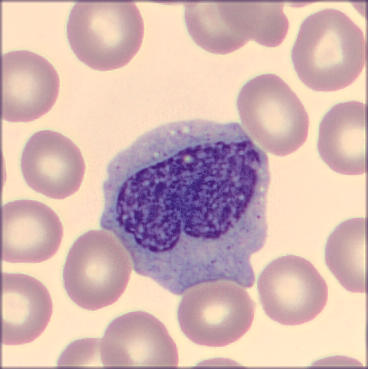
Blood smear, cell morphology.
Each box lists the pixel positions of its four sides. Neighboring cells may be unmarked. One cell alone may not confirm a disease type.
Monocyte: left=97, top=117, right=272, bottom=297